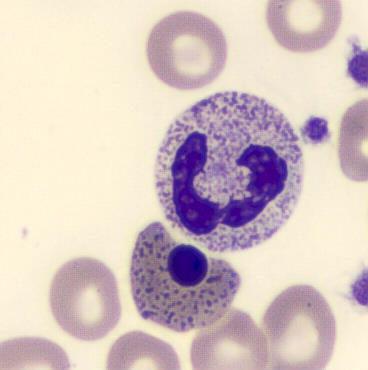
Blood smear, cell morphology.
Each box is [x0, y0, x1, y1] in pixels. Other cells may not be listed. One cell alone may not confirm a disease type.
Erythroblast: [128, 219, 241, 333]